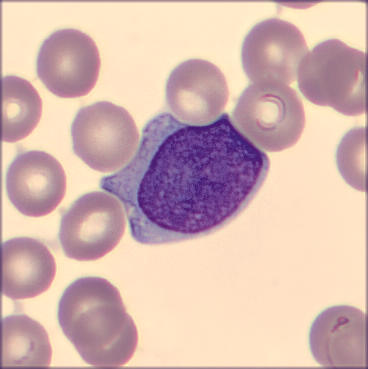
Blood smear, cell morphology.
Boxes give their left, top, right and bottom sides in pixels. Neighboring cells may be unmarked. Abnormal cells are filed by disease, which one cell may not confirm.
Undifferentiated blast: left=99, top=106, right=270, bottom=247